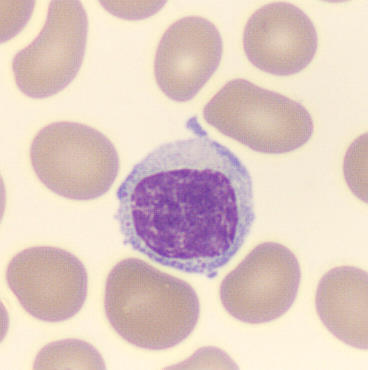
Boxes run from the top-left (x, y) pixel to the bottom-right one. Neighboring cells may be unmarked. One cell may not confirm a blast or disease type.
Microscope photo of a blood film.
Large granular lymphocyte: (114, 133) to (257, 280)